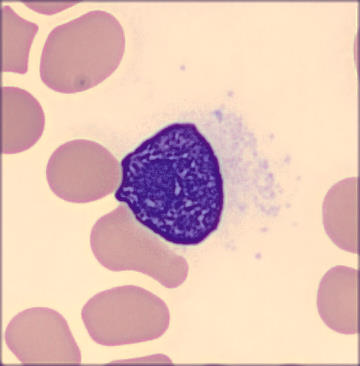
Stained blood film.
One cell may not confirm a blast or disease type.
Lysed cell.